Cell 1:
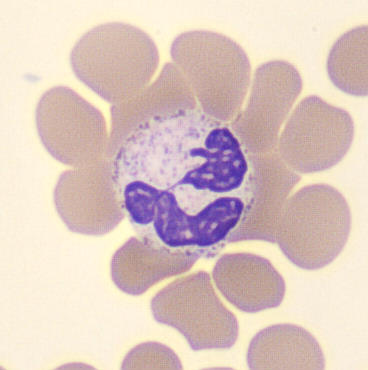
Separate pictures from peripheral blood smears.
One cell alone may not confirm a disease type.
Neutrophil.
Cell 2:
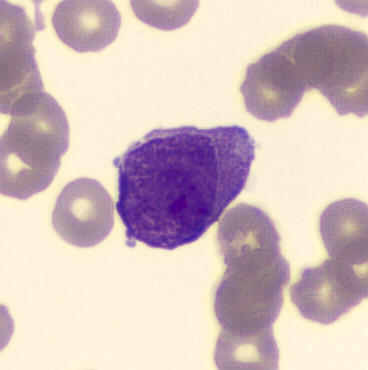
Acute promyelocytic leukemia (AML-M3) cell.